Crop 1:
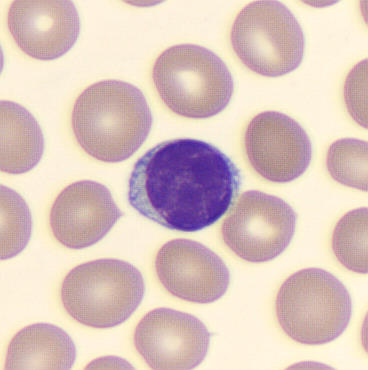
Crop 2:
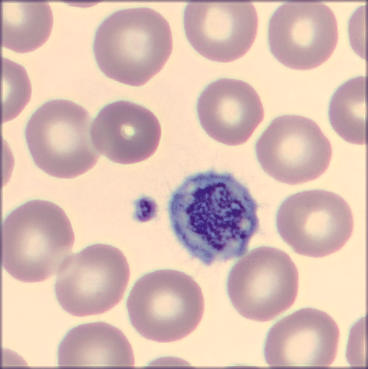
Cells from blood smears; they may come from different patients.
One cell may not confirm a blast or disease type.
Crop 1: chronic lymphocytic leukemia cell
Crop 2: giant platelet